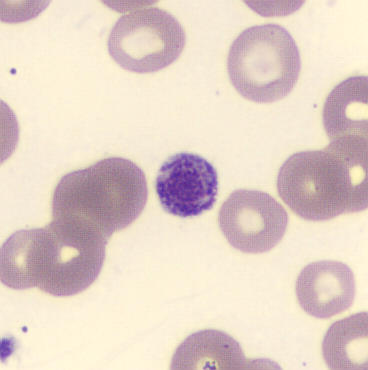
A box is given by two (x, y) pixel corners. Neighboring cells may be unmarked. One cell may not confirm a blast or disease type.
Peripheral blood smear.
Giant platelet: (152, 151)-(224, 220)